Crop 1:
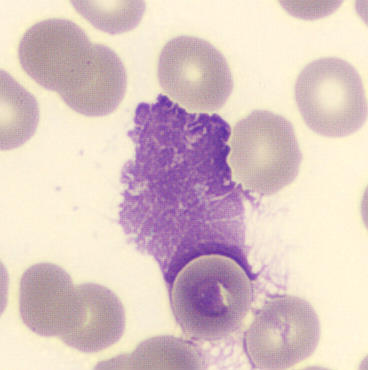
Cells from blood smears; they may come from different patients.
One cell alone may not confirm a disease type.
Lysed cell.
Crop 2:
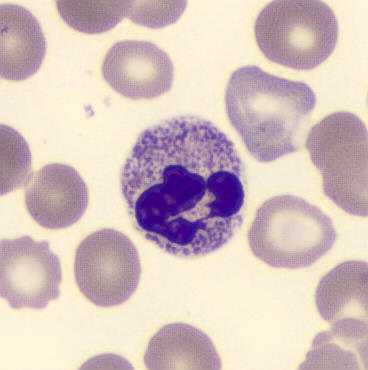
Neutrophil.
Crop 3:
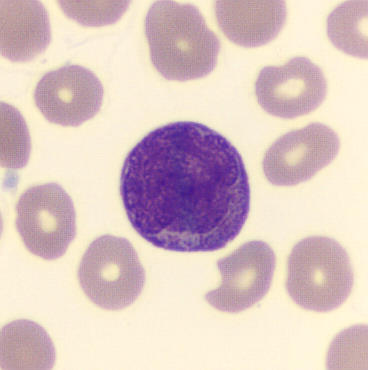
Acute promyelocytic leukemia (AML-M3) cell.
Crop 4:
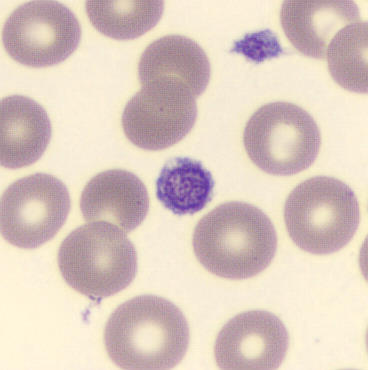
Giant platelet.
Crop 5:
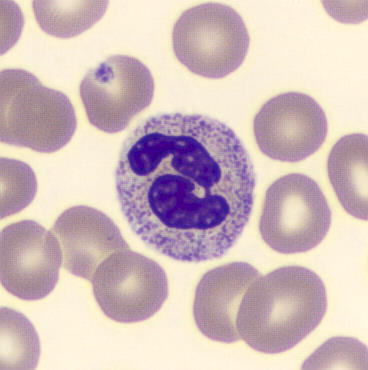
Neutrophil.
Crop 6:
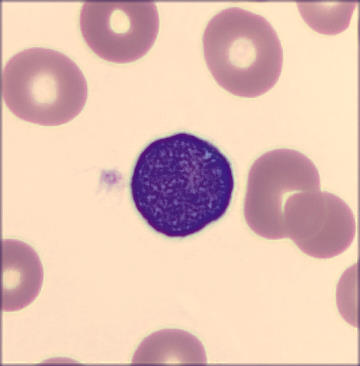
Lymphoblast.
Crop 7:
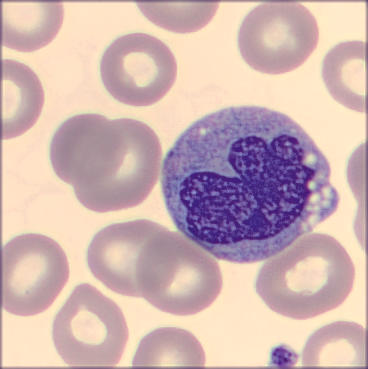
Monocyte.
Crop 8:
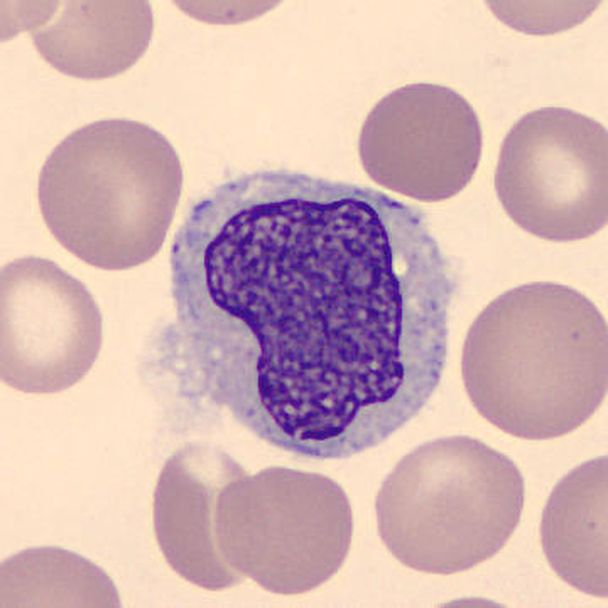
Monocyte.